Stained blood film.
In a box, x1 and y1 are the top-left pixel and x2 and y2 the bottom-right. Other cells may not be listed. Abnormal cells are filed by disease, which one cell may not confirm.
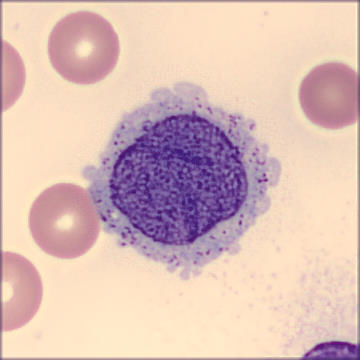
x1=84 y1=82 x2=268 y2=282: monoblast
x1=278 y1=339 x2=358 y2=359: monoblast